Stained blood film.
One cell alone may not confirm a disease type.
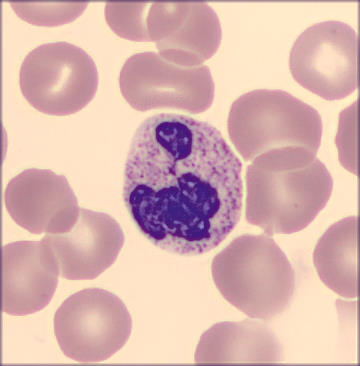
Neutrophil.